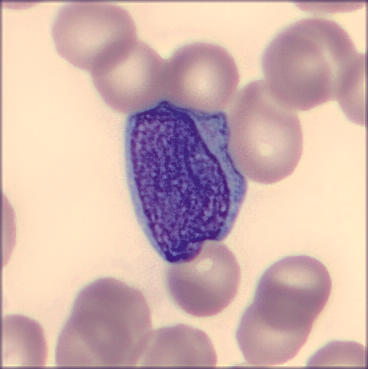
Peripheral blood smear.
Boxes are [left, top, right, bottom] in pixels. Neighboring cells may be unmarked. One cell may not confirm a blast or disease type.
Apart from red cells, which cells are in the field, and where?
Myeloblast: [120, 96, 247, 263]